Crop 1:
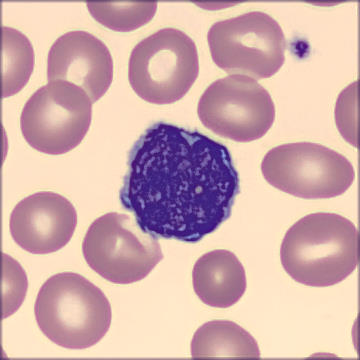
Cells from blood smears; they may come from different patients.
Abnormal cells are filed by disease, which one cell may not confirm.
Chronic lymphocytic leukemia cell.
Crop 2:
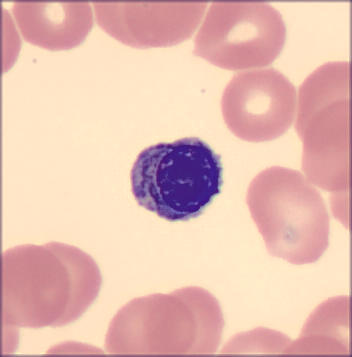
Erythroblast.
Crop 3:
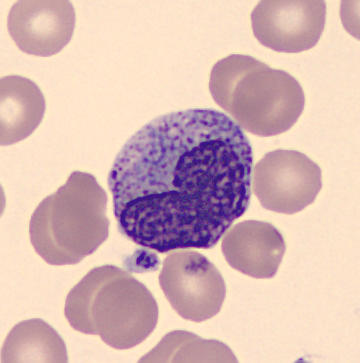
Metamyelocyte.
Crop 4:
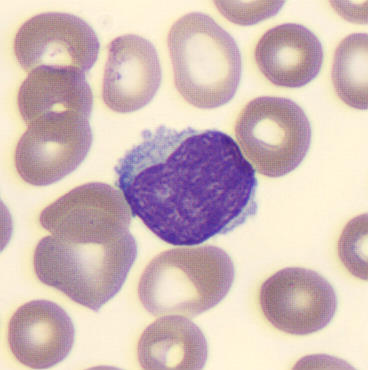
Mantle cell lymphoma cell.
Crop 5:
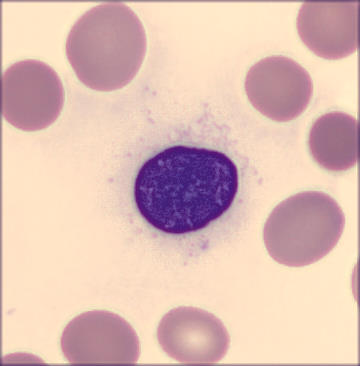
Lysed cell.
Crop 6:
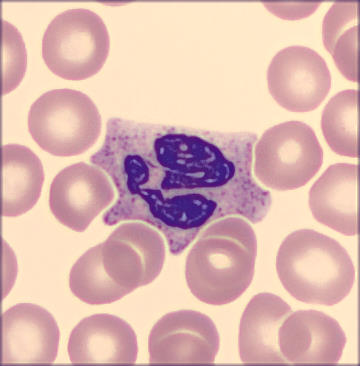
Neutrophil.